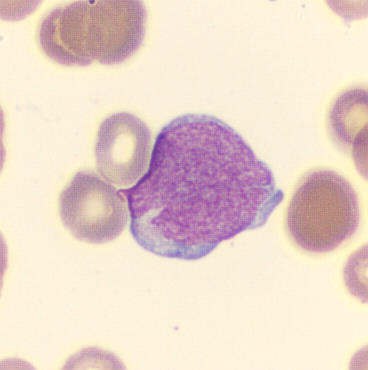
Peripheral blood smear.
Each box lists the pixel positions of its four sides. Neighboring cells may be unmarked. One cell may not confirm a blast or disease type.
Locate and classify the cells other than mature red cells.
Acute promyelocytic leukemia (AML-M3) cell: left=125, top=109, right=283, bottom=265